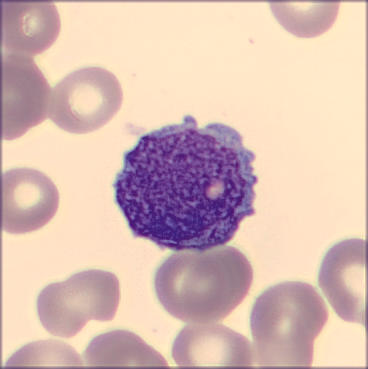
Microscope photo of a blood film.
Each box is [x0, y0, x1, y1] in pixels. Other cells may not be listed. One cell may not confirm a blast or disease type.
[112, 116, 258, 254]: acute promyelocytic leukemia (AML-M3) cell